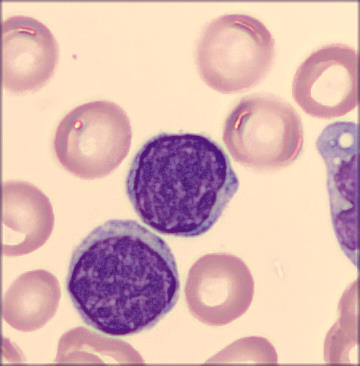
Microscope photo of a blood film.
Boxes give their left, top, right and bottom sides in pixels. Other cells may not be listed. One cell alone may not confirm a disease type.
Chronic lymphocytic leukemia cell: left=65, top=217, right=179, bottom=338
Chronic lymphocytic leukemia cell: left=124, top=130, right=238, bottom=238